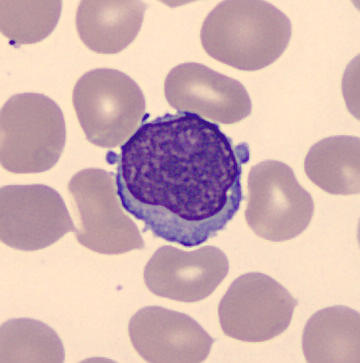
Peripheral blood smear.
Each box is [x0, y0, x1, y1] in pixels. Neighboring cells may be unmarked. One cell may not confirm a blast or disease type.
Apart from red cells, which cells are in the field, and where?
Lymphocyte: [117, 111, 244, 249]